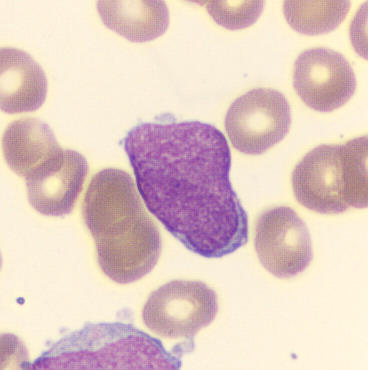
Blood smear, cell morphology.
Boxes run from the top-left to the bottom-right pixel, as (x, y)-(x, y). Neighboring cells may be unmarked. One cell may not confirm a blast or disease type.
Acute promyelocytic leukemia (AML-M3) cell: (122, 109)-(252, 260)